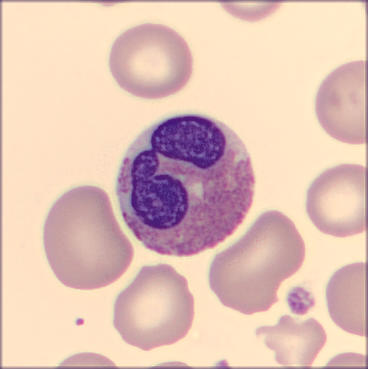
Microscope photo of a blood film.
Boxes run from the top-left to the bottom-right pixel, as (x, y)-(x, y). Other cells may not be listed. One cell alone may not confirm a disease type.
Eosinophil: (114, 112)-(255, 260)